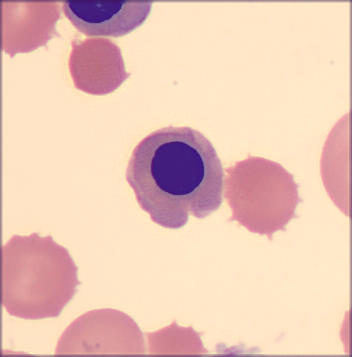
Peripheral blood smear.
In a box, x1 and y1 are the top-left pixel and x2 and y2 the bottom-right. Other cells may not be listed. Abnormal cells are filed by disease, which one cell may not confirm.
Erythroblast: x1=60 y1=0 x2=155 y2=38
Erythroblast: x1=127 y1=123 x2=223 y2=228